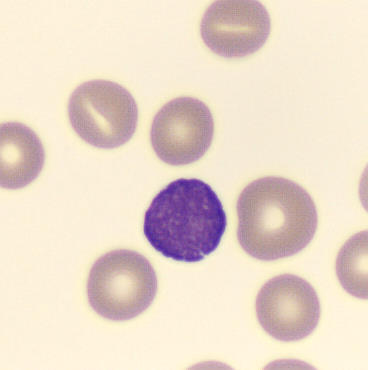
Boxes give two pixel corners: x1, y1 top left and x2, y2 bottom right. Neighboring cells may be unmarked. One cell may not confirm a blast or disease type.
Blood smear, cell morphology.
Follicular lymphoma cell: x1=142 y1=174 x2=227 y2=263